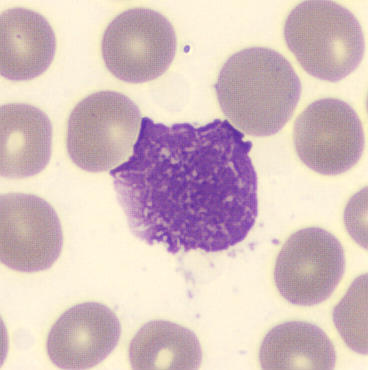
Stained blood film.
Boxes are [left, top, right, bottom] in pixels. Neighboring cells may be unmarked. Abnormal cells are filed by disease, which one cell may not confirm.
[109, 116, 263, 259]: lysed cell